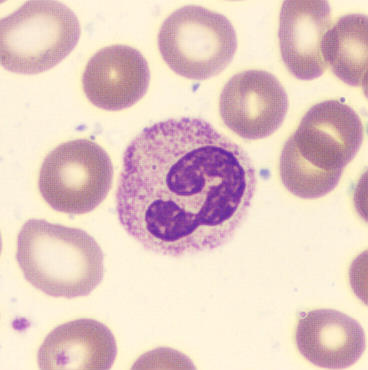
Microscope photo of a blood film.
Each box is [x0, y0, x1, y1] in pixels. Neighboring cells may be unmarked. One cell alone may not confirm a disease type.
Neutrophil: [113, 114, 258, 262]